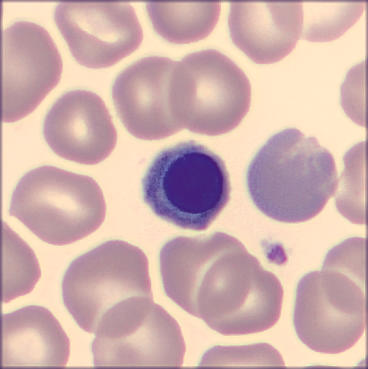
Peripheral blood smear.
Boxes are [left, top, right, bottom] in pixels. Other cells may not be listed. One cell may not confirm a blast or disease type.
[140, 138, 231, 230]: erythroblast